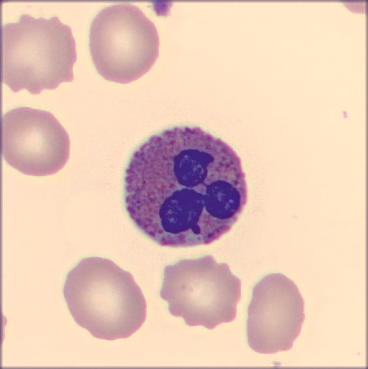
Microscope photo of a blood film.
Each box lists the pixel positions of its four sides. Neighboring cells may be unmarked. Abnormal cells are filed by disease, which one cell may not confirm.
Eosinophil: left=121, top=123, right=248, bottom=250